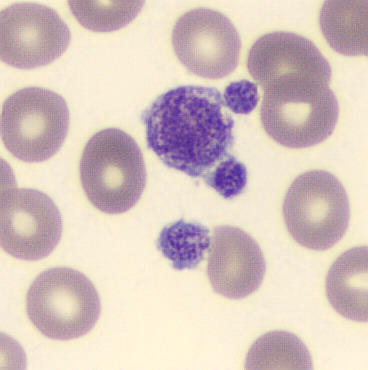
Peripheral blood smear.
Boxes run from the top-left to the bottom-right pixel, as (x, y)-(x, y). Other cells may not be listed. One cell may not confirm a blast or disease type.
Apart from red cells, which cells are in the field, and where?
Giant platelet: (142, 81)-(238, 179)